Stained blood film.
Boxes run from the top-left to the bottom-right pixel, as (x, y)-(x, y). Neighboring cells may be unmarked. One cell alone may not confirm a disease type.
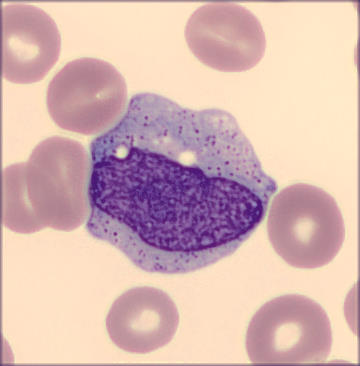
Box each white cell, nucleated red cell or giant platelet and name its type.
Monocyte: (83, 89)-(273, 278)